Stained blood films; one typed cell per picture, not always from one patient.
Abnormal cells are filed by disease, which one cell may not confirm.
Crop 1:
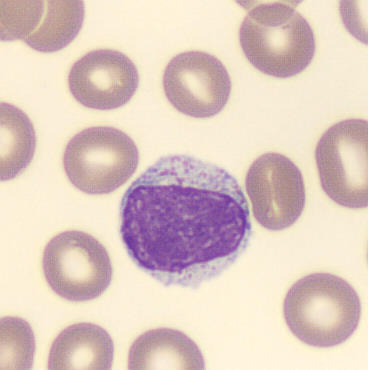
Large granular lymphocyte.
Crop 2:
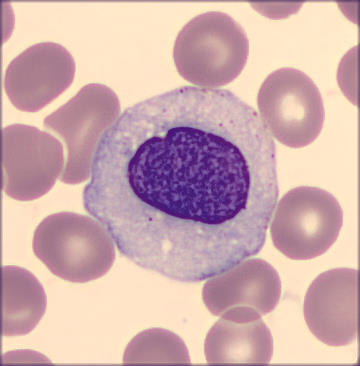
Monocyte.
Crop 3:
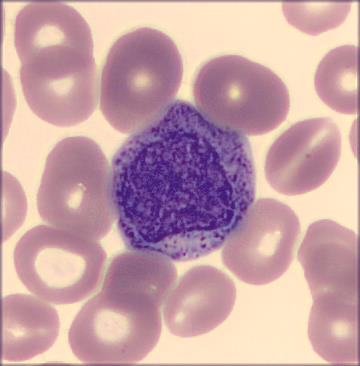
Myelocyte.
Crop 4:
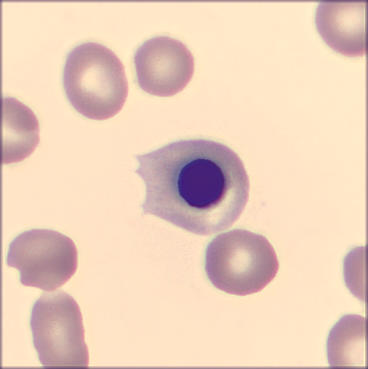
Erythroblast.
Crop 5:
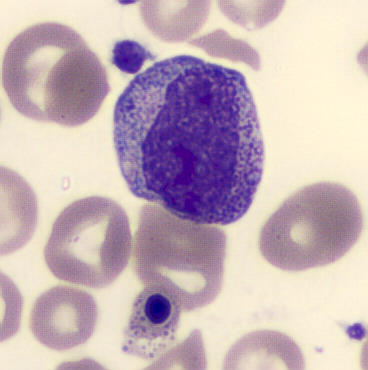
Promyelocyte.
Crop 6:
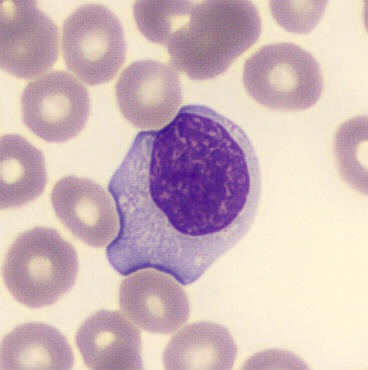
Hyperbasophilic/activated lymphocyte.